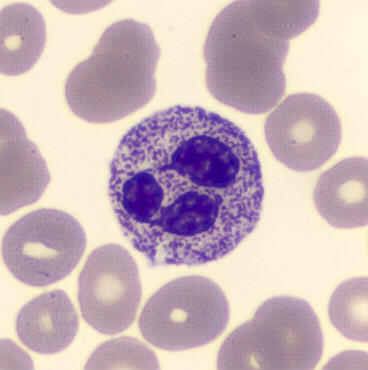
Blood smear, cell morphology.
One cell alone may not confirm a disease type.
Neutrophil.